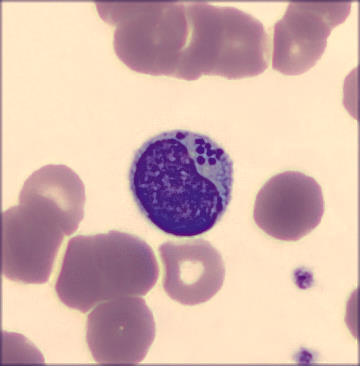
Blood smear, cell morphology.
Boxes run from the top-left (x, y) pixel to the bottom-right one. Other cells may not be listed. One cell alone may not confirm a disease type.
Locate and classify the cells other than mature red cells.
Large granular lymphocyte: (126, 126) to (235, 238)